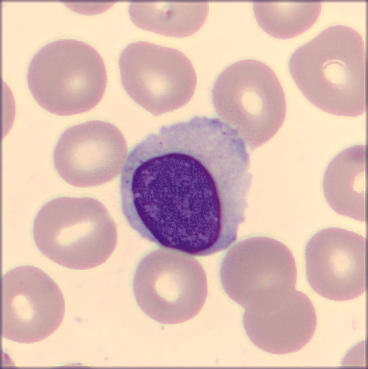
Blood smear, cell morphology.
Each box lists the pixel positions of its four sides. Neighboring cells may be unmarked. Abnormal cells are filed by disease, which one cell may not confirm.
Chronic lymphocytic leukemia cell: left=119, top=116, right=253, bottom=258